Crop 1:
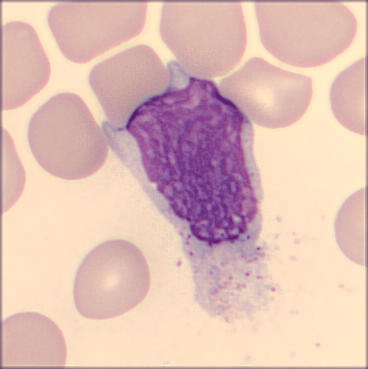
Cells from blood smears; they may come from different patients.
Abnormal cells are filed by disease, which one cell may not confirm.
Monocyte.
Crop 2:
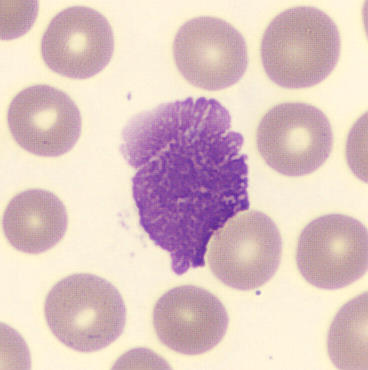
Lysed cell.
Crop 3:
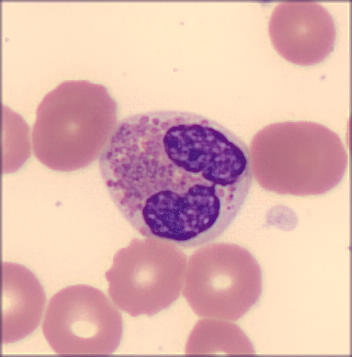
Eosinophil.
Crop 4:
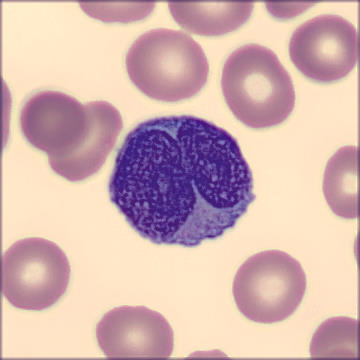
Acute promyelocytic leukemia (AML-M3) cell.